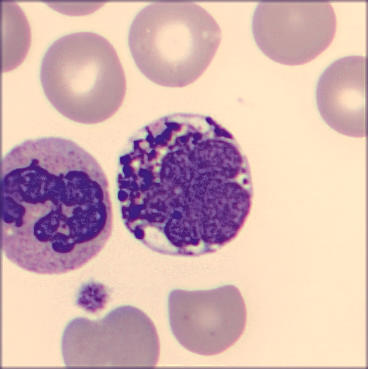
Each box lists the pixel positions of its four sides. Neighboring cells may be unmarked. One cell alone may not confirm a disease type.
Blood smear, cell morphology.
Neutrophil: left=0, top=135, right=114, bottom=277
Basophil: left=115, top=107, right=254, bottom=260